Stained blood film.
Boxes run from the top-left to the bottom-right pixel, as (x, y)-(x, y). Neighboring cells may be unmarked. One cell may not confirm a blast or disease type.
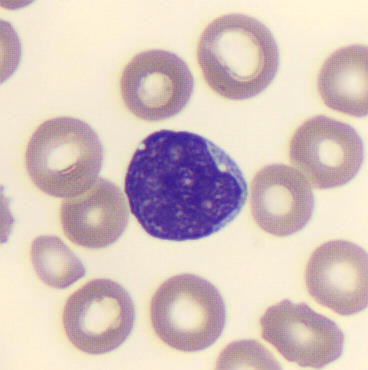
Lymphoblast: (122, 125)-(250, 245)